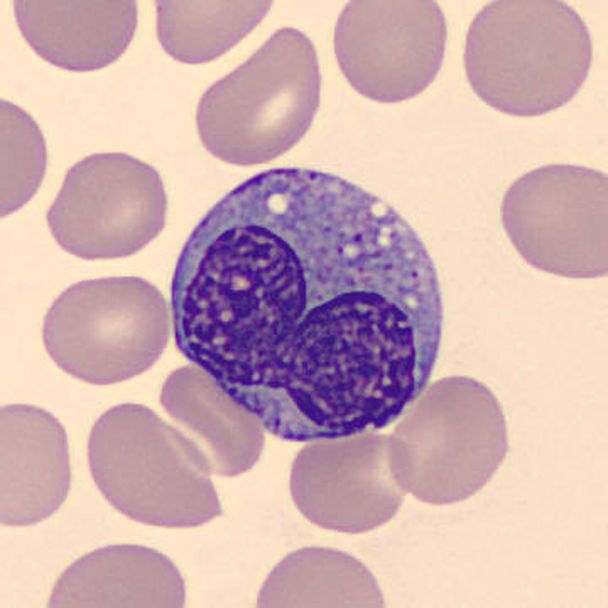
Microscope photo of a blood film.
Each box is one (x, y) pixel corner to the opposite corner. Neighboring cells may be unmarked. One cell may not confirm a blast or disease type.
Monocyte: (167, 161) to (451, 444)